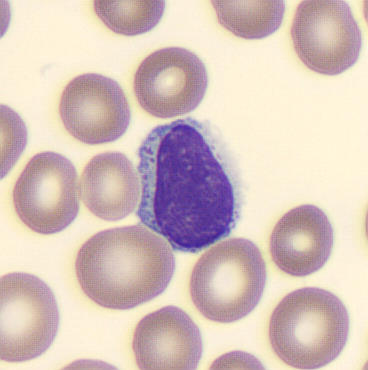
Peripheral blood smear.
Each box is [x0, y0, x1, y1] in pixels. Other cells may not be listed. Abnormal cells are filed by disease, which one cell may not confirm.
Large granular lymphocyte: [132, 108, 245, 254]